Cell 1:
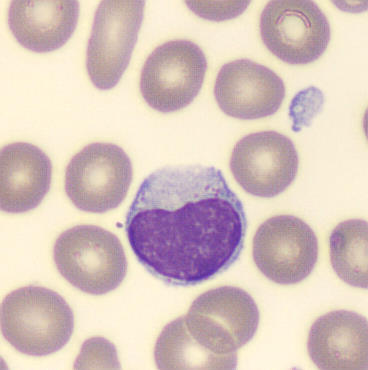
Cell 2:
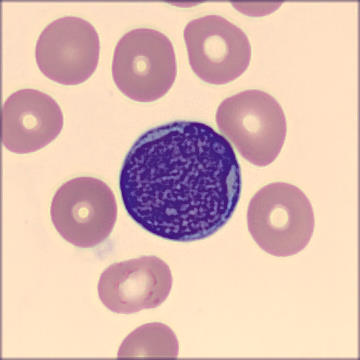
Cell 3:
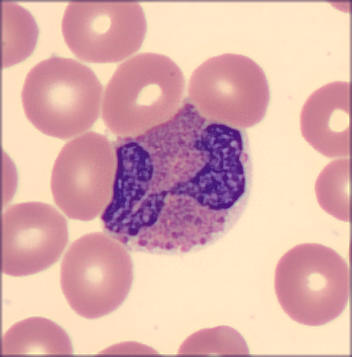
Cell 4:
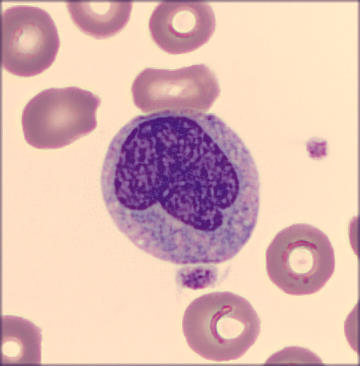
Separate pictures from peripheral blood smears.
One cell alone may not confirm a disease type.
Cell 1: large granular lymphocyte
Cell 2: lymphoblast
Cell 3: eosinophil
Cell 4: monocyte